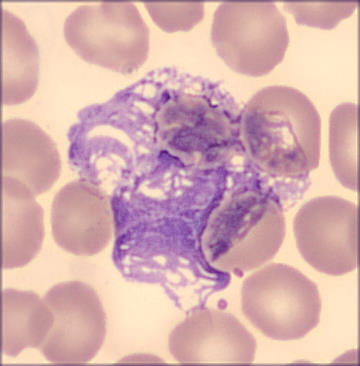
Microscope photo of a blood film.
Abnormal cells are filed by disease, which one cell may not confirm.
Cell type: lysed cell.